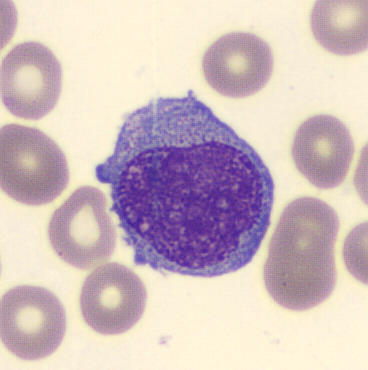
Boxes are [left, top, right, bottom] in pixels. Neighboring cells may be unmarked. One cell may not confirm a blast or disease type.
Microscope photo of a blood film.
[95, 90, 278, 280]: monocyte